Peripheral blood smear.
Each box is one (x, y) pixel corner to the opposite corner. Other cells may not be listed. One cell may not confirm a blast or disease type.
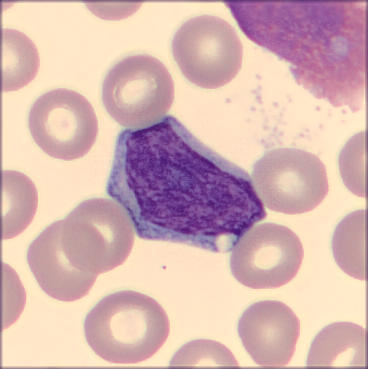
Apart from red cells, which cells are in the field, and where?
Chronic lymphocytic leukemia cell: (104, 111) to (262, 254)
Lysed cell: (238, 5) to (368, 118)